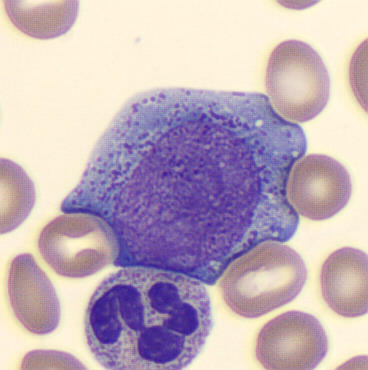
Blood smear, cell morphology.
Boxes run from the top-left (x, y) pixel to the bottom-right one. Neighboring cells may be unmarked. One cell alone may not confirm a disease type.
Myeloblast: (63, 87) to (309, 290)
Neutrophil: (71, 253) to (205, 364)